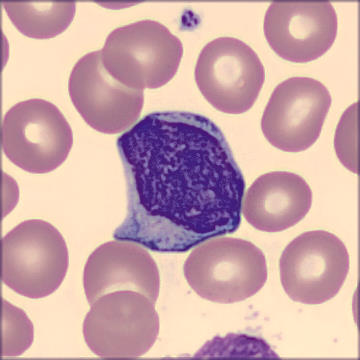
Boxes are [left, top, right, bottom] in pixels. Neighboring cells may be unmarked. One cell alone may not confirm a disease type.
Blood smear, cell morphology.
Chronic lymphocytic leukemia cell: [113, 109, 246, 253]